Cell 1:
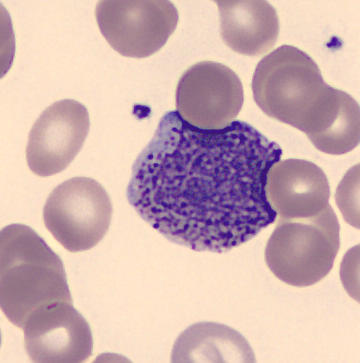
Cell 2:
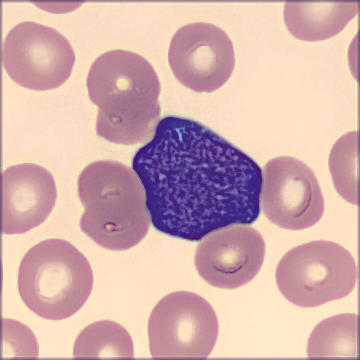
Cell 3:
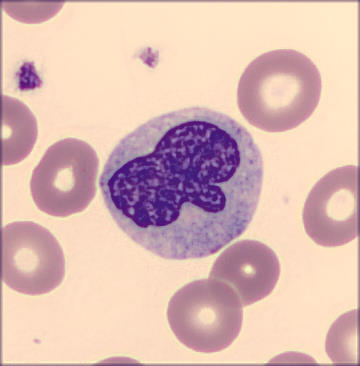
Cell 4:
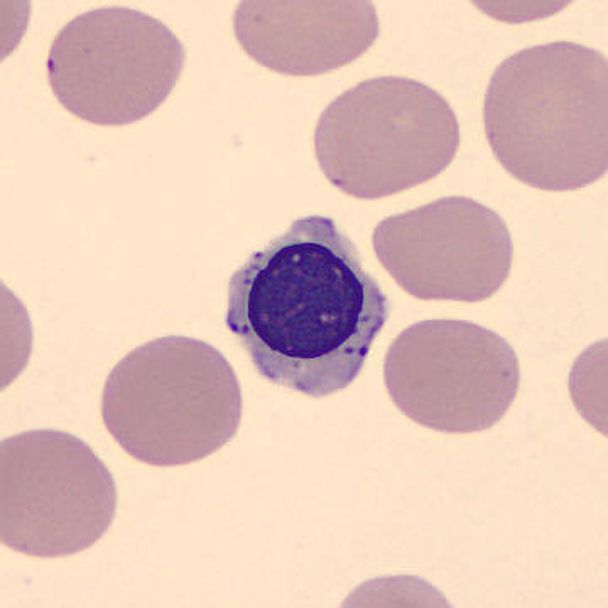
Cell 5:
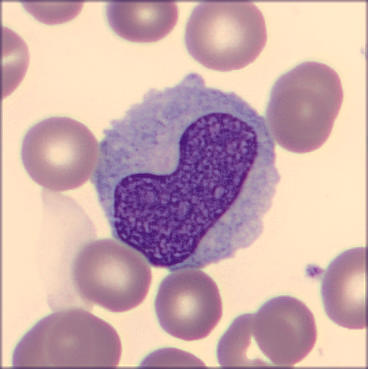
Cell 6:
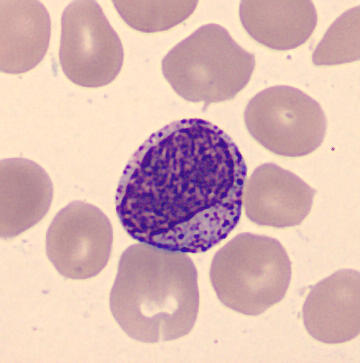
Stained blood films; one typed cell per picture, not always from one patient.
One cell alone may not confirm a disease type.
Cell 1: myelocyte
Cell 2: undifferentiated blast
Cell 3: monocyte
Cell 4: erythroblast
Cell 5: monocyte
Cell 6: myelocyte